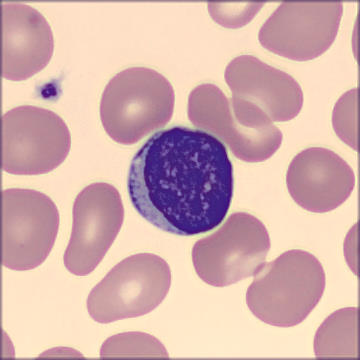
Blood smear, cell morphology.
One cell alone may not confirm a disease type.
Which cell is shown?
Chronic lymphocytic leukemia cell.